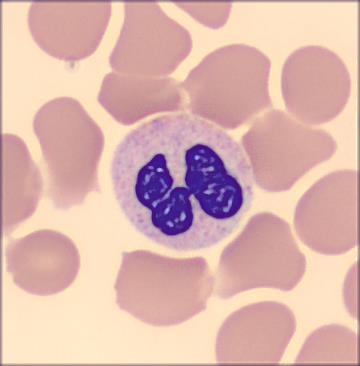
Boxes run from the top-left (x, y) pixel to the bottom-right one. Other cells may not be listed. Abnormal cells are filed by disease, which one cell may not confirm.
Peripheral blood smear.
Neutrophil: (109, 112) to (254, 255)